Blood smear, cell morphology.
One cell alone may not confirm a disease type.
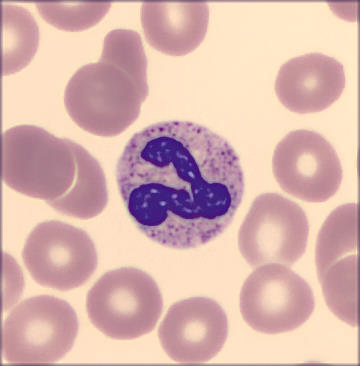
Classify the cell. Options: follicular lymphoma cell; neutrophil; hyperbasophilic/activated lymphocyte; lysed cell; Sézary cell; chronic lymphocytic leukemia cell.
Neutrophil.